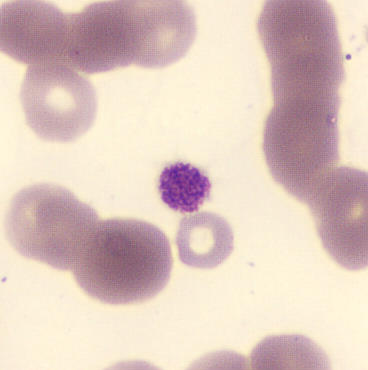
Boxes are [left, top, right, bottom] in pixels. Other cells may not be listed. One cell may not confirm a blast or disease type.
Blood smear, cell morphology.
Giant platelet: [153, 160, 214, 213]